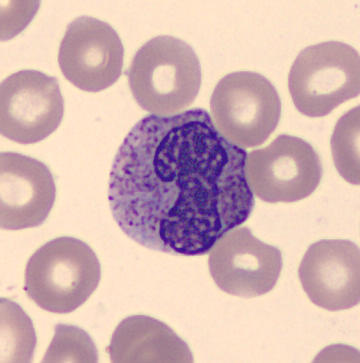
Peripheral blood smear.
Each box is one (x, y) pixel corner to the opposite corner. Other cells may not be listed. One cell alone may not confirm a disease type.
(105, 102) to (254, 257): metamyelocyte